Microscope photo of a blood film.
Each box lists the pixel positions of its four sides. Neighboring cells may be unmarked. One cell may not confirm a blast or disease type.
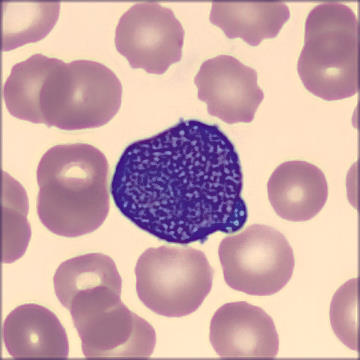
Lymphoblast: left=108, top=117, right=248, bottom=247